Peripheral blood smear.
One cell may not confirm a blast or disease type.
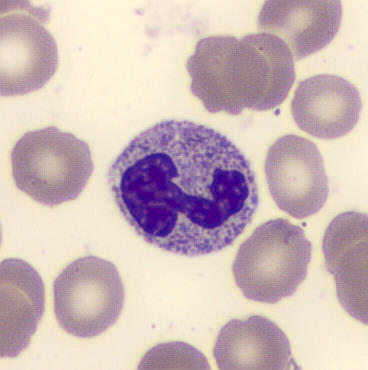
Cell type: neutrophil.